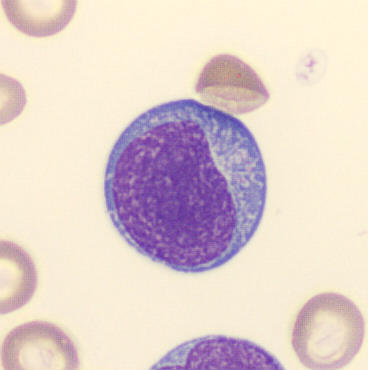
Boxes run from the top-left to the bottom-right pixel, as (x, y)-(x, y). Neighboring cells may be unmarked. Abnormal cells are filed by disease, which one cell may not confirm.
Blood smear, cell morphology.
(99, 97)-(271, 277): hyperbasophilic/activated lymphocyte